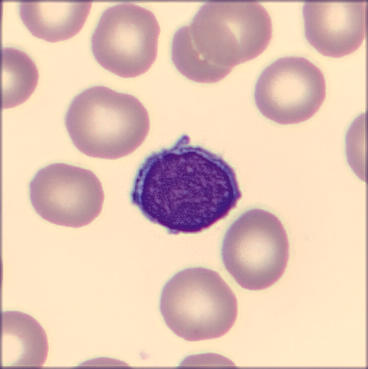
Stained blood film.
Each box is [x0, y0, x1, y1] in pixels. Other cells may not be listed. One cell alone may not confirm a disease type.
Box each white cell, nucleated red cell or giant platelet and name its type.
Chronic lymphocytic leukemia cell: [129, 135, 241, 235]